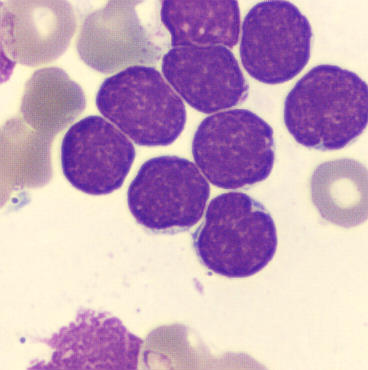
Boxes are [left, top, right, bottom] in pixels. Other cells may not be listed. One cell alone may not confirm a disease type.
Blood smear, cell morphology.
7 cells are marked: follicular lymphoma cell (7).
Follicular lymphoma cell: [58, 116, 135, 196]
Follicular lymphoma cell: [88, 52, 185, 139]
Follicular lymphoma cell: [124, 153, 210, 236]
Follicular lymphoma cell: [185, 104, 289, 174]
Follicular lymphoma cell: [192, 190, 281, 279]
Follicular lymphoma cell: [239, 0, 313, 84]
Follicular lymphoma cell: [281, 63, 367, 152]